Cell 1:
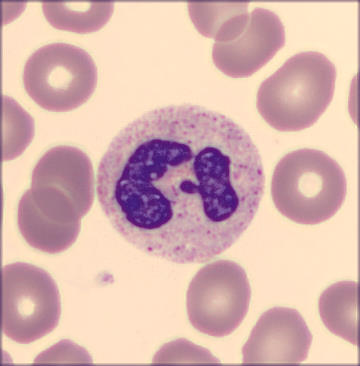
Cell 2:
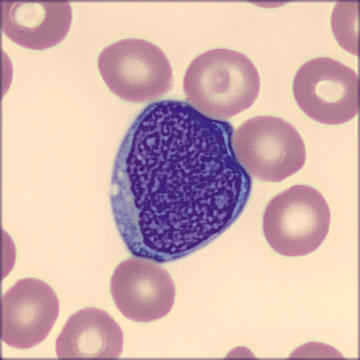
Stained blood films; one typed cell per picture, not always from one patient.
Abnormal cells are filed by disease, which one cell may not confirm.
Cell 1: neutrophil
Cell 2: undifferentiated blast